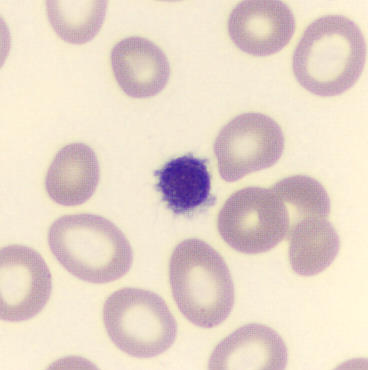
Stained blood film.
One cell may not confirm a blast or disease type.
This is a giant platelet.